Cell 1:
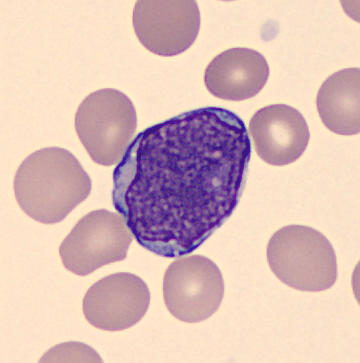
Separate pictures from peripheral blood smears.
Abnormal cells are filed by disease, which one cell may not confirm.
Lymphoblast.
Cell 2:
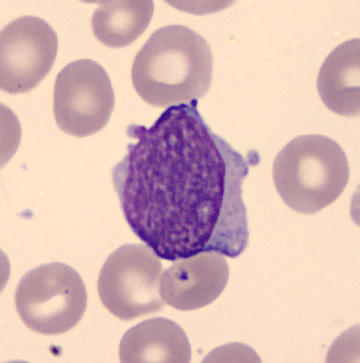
Lymphoblast.
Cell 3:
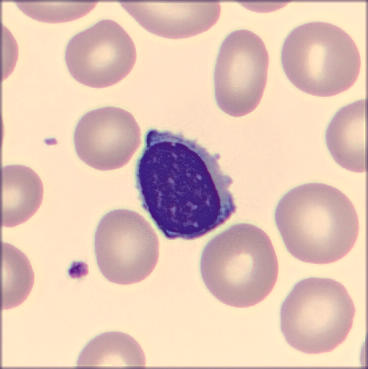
Chronic lymphocytic leukemia cell.
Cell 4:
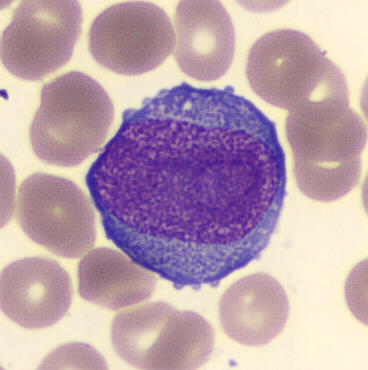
Monoblast.
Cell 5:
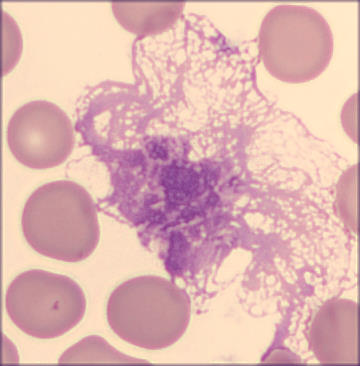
Lysed cell.
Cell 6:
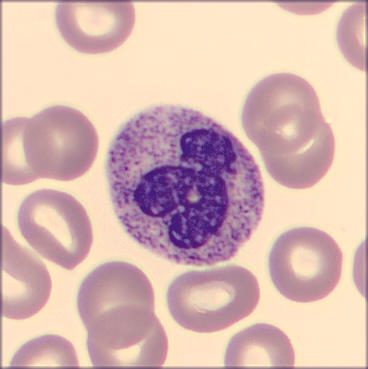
Neutrophil.